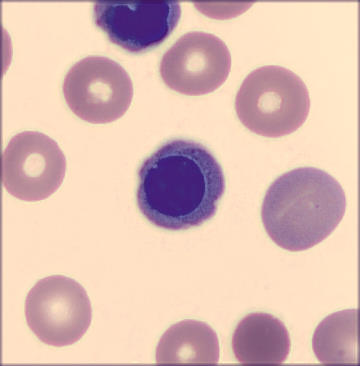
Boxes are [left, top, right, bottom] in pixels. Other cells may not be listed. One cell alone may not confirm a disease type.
Peripheral blood smear.
Erythroblast: [88, 0, 184, 53]
Erythroblast: [133, 136, 225, 231]